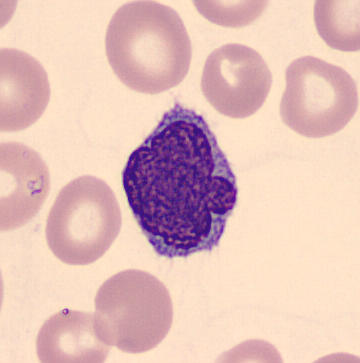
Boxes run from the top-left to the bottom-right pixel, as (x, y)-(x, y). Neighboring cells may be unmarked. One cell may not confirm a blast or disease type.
Blood smear, cell morphology.
(120, 104)-(239, 260): marginal zone lymphoma cell